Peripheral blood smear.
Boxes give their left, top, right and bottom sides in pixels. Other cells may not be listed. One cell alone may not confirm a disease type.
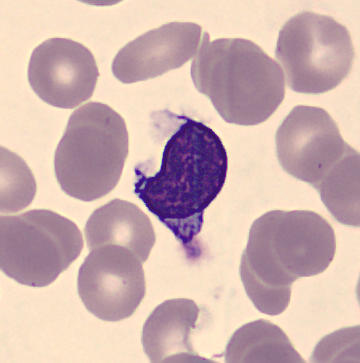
left=132, top=109, right=228, bottom=259: lymphocyte